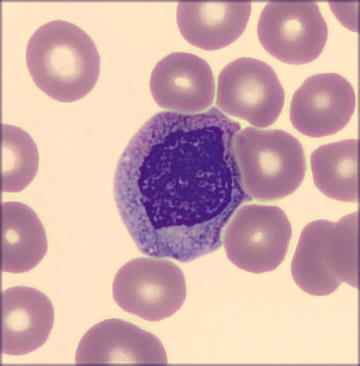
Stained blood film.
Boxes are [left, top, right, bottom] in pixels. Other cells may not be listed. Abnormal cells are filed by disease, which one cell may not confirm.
[110, 109, 247, 263]: myelocyte